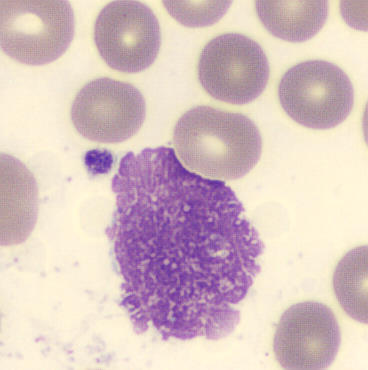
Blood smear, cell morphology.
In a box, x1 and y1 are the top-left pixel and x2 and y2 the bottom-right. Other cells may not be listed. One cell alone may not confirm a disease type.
Lysed cell: x1=104 y1=143 x2=265 y2=343